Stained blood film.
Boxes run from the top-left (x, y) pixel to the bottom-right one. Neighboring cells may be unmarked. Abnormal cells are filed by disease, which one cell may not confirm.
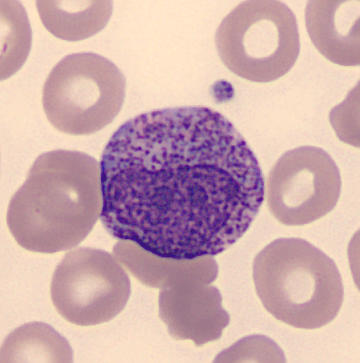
Promyelocyte: (96, 102) to (263, 286)